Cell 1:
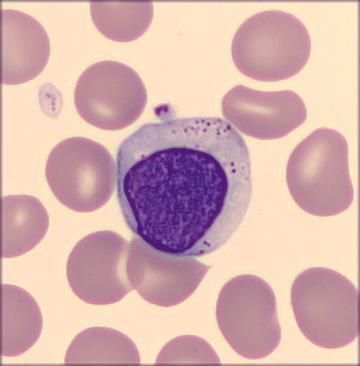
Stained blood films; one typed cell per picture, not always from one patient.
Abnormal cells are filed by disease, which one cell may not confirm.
Large granular lymphocyte.
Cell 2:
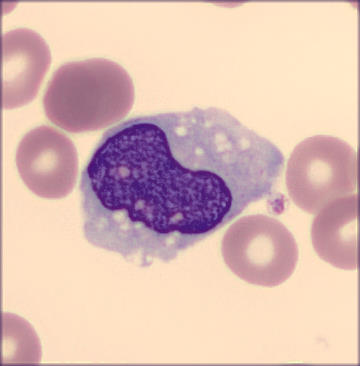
Monocyte.
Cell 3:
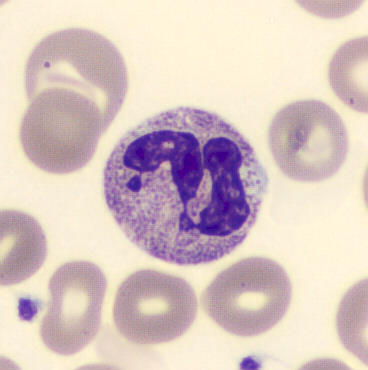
Neutrophil.
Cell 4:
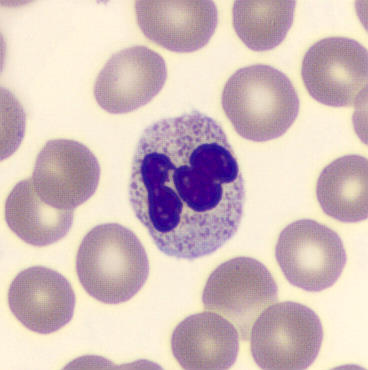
Neutrophil.